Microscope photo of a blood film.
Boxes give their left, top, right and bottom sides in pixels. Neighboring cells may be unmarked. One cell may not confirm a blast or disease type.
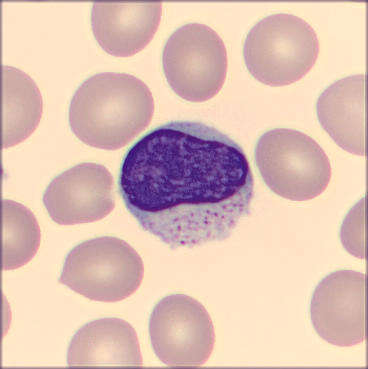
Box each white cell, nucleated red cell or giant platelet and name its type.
Large granular lymphocyte: left=117, top=117, right=255, bottom=249